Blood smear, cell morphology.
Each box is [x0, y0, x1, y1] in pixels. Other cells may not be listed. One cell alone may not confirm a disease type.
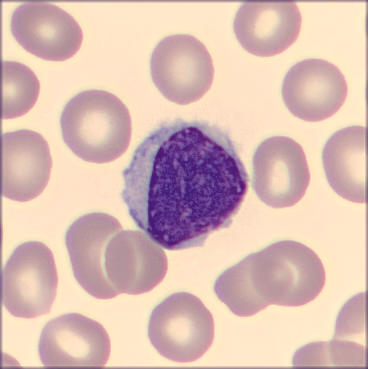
[120, 117, 249, 250]: chronic lymphocytic leukemia cell